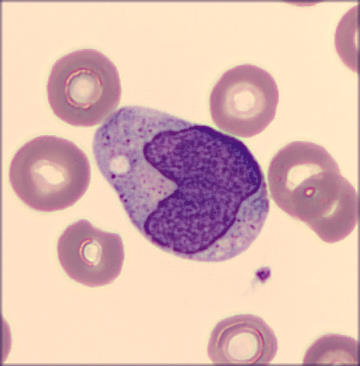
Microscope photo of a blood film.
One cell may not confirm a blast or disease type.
Monocyte.